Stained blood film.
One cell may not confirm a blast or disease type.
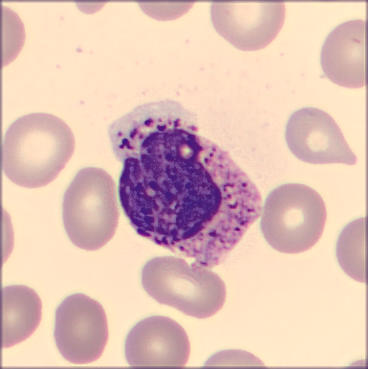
Cell type: basophil.